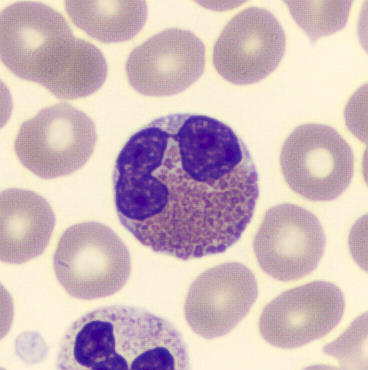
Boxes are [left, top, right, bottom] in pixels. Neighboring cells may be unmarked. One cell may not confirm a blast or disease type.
Stained blood film.
Neutrophil: [40, 296, 197, 370]
Eosinophil: [110, 109, 262, 262]